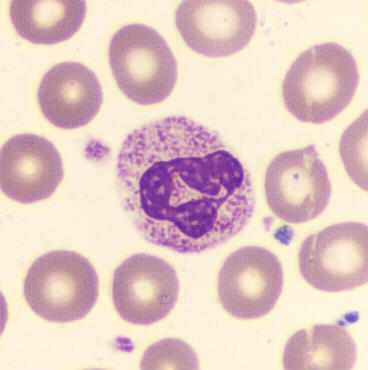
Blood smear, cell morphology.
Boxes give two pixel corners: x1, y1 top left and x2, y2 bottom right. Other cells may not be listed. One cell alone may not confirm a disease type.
x1=113 y1=114 x2=257 y2=258: neutrophil